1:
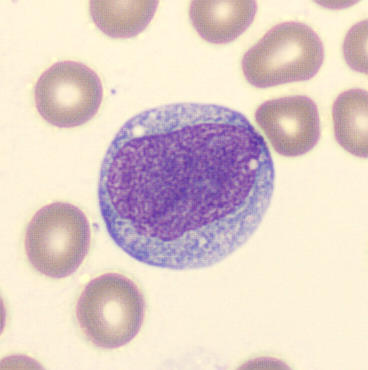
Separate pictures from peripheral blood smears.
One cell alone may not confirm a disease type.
Monoblast.
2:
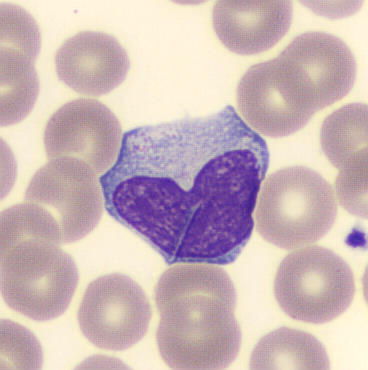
Hyperbasophilic/activated lymphocyte.